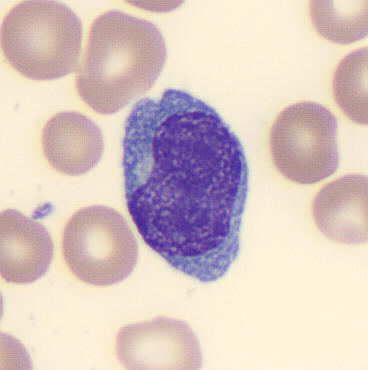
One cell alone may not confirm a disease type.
Stained blood film.
Cell type: hyperbasophilic/activated lymphocyte.